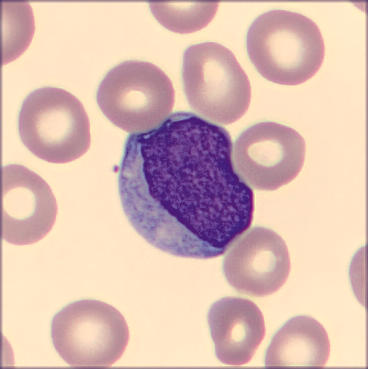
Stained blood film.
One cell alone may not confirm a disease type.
This is a myeloblast.